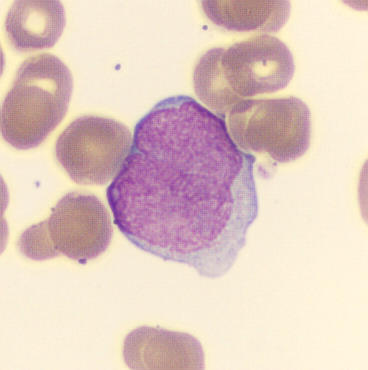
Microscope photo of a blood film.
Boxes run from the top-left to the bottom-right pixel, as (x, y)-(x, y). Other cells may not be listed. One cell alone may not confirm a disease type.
Acute promyelocytic leukemia (AML-M3) cell: (103, 91)-(261, 280)